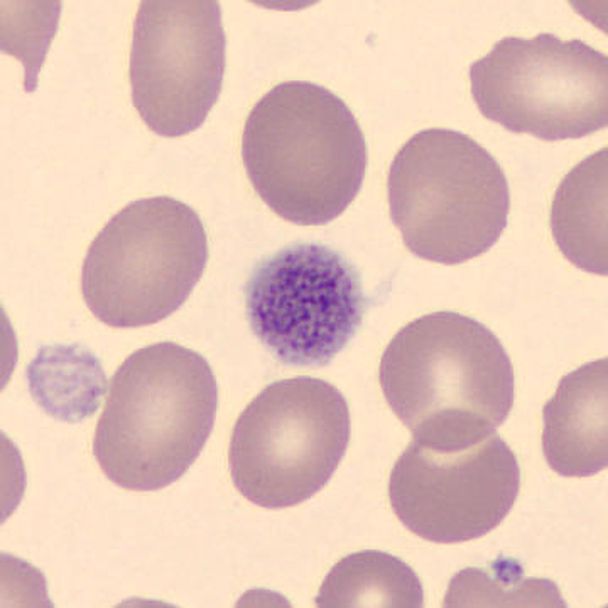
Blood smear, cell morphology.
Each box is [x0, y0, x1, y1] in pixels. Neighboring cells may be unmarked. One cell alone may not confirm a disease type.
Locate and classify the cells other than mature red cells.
Giant platelet: [250, 232, 370, 360]